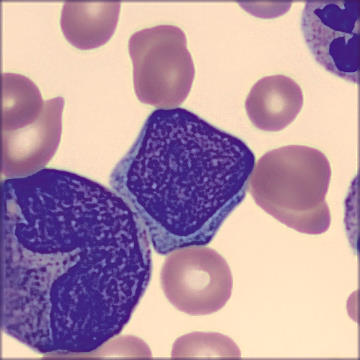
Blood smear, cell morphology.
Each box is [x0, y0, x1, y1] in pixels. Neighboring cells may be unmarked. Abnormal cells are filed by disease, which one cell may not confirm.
[110, 106, 255, 254]: undifferentiated blast
[297, 2, 360, 86]: neutrophil